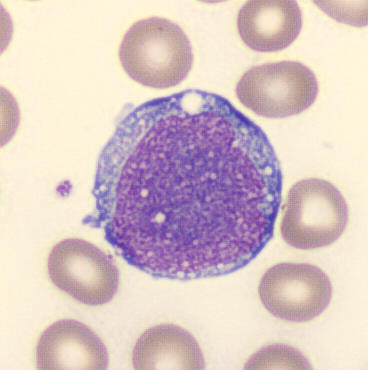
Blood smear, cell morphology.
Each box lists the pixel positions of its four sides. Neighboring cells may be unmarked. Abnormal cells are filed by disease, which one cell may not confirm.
Monoblast: left=86, top=85, right=285, bottom=287